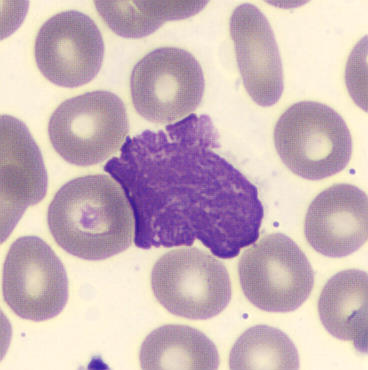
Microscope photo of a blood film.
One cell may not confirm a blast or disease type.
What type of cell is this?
Lysed cell.